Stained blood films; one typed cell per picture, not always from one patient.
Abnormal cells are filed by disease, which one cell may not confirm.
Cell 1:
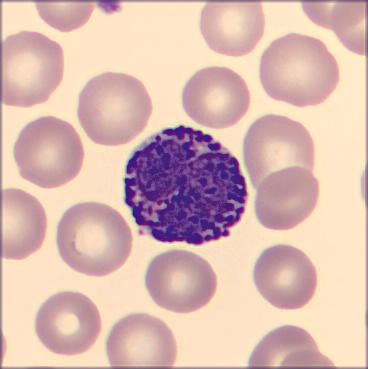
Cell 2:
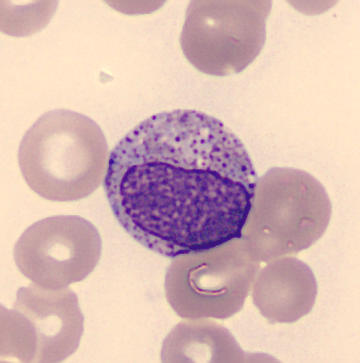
Cell 1: basophil
Cell 2: myelocyte